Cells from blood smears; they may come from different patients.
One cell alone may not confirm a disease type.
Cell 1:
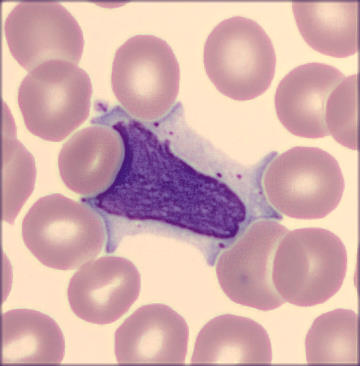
Large granular lymphocyte.
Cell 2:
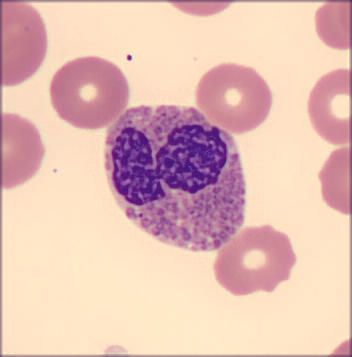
Eosinophil.
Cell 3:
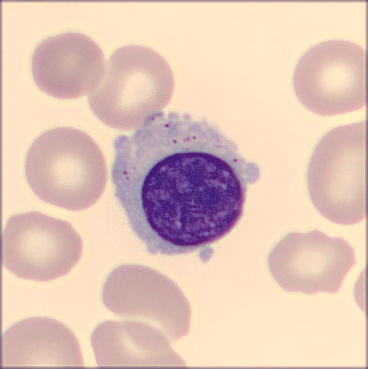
Large granular lymphocyte.
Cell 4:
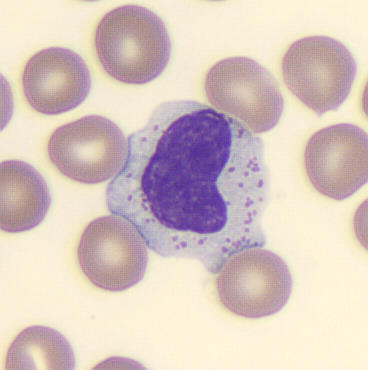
Large granular lymphocyte.